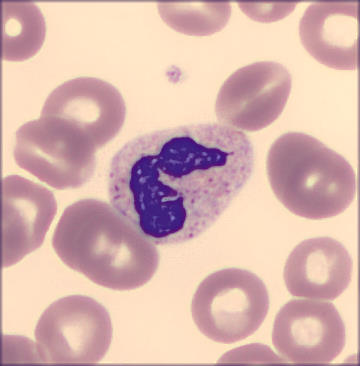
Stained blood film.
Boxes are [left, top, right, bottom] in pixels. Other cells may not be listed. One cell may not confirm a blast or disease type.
[107, 121, 254, 247]: neutrophil